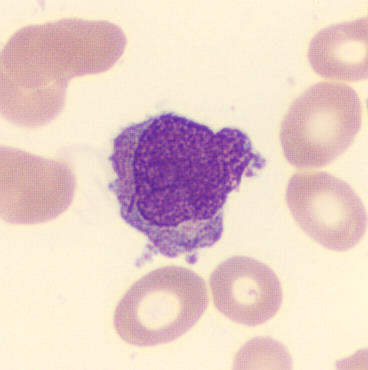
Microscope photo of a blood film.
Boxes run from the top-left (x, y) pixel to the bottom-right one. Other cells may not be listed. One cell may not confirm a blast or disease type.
(108, 106) to (258, 261): acute promyelocytic leukemia (AML-M3) cell